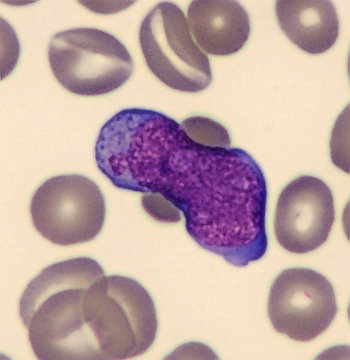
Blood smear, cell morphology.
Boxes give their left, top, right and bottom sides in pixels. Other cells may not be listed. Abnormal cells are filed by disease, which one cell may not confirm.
Myeloblast: left=92, top=105, right=271, bottom=268